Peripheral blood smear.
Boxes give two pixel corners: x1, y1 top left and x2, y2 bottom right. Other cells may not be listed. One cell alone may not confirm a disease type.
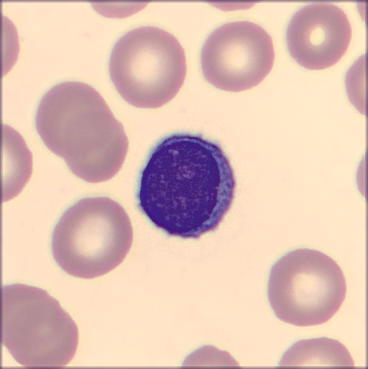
x1=135 y1=128 x2=237 y2=239: chronic lymphocytic leukemia cell